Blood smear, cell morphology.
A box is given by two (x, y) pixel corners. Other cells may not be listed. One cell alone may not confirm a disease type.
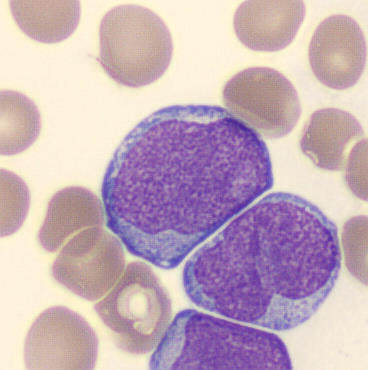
3 cells are marked: monoblast (3).
(99, 100)-(275, 270): monoblast
(130, 314)-(299, 370): monoblast
(180, 191)-(346, 334): monoblast